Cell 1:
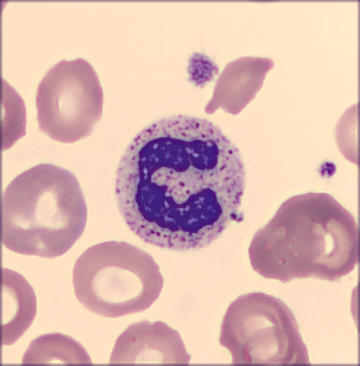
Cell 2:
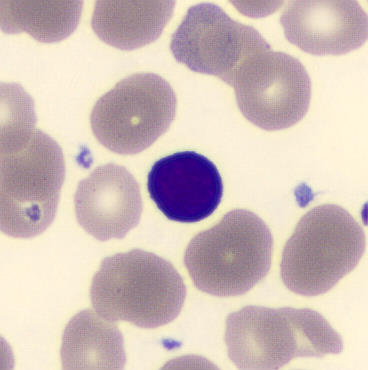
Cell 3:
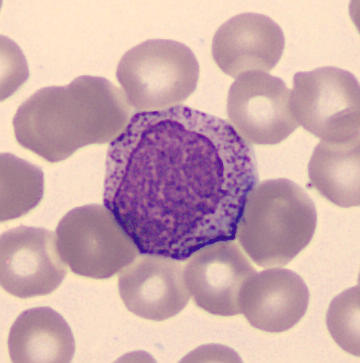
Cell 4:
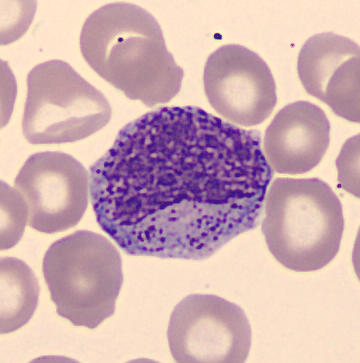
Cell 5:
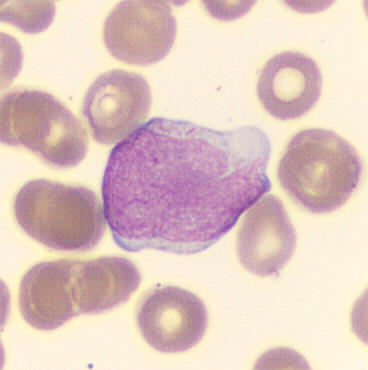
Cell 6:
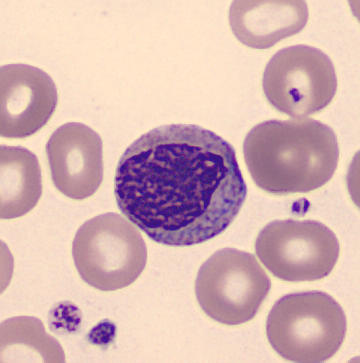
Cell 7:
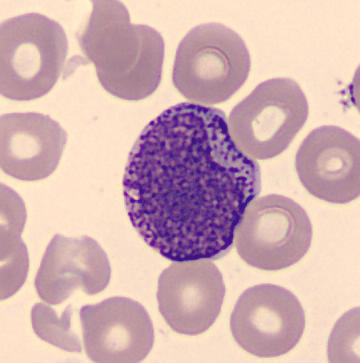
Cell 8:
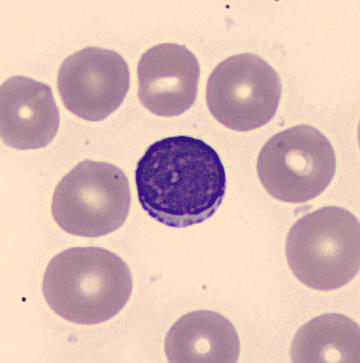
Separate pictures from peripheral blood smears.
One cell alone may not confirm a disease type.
Cell 1: neutrophil
Cell 2: chronic lymphocytic leukemia cell
Cell 3: myelocyte
Cell 4: promyelocyte
Cell 5: acute promyelocytic leukemia (AML-M3) cell
Cell 6: myelocyte
Cell 7: promyelocyte
Cell 8: chronic lymphocytic leukemia cell